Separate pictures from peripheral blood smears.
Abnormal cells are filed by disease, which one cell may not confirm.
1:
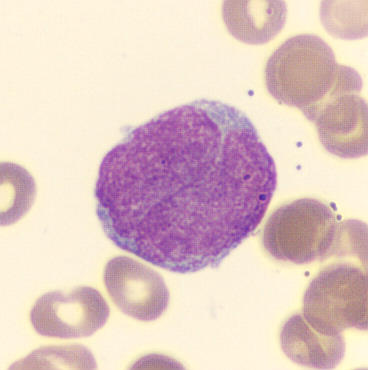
Acute promyelocytic leukemia (AML-M3) cell.
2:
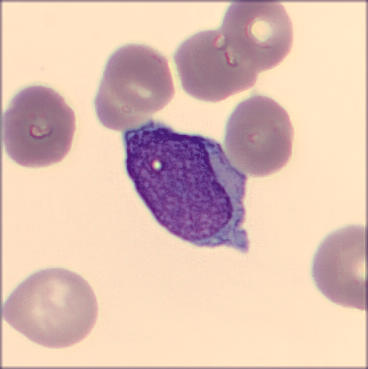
Undifferentiated blast.
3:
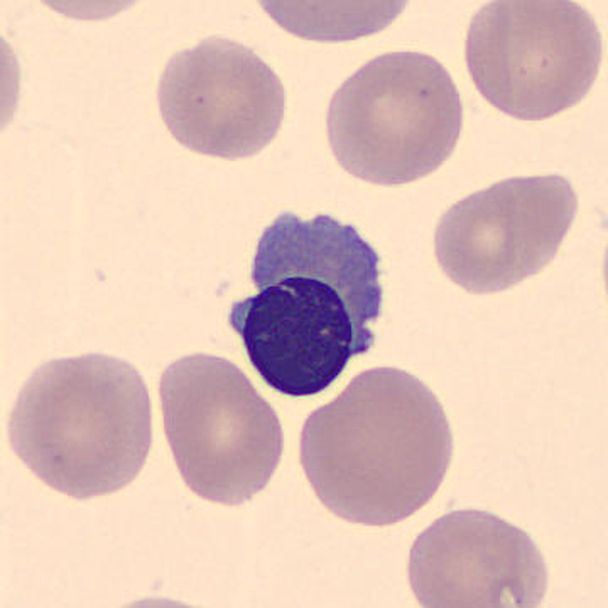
Erythroblast.
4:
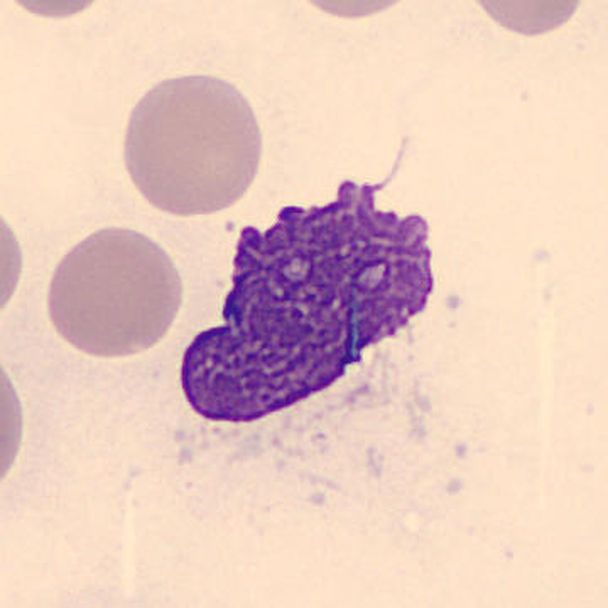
Lysed cell.